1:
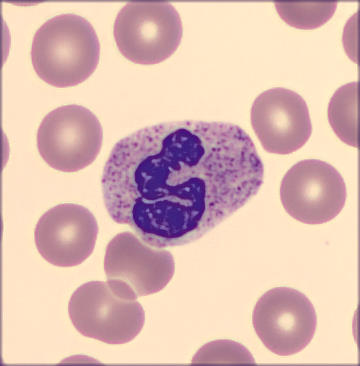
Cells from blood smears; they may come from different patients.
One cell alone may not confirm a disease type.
Neutrophil.
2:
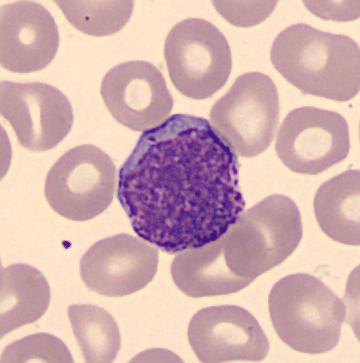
Myelocyte.
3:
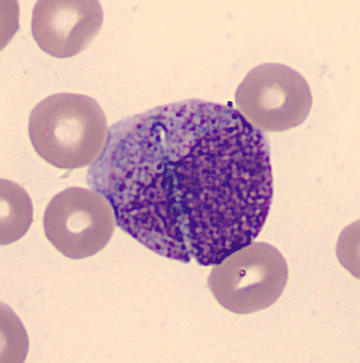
Promyelocyte.
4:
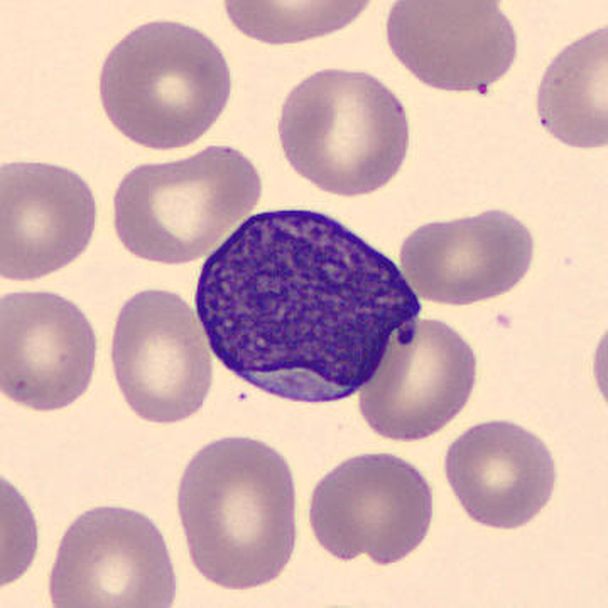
Myeloblast.
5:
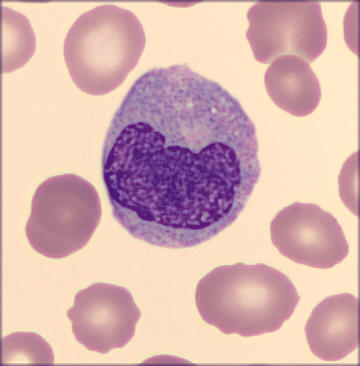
Monocyte.
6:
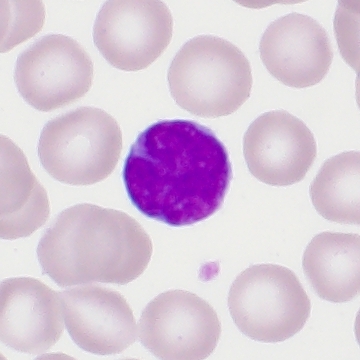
Follicular lymphoma cell.